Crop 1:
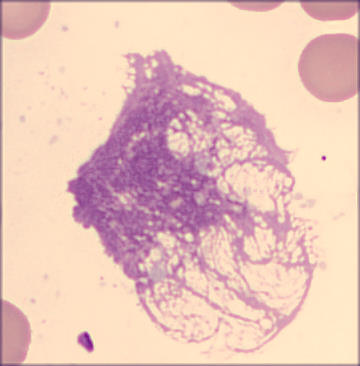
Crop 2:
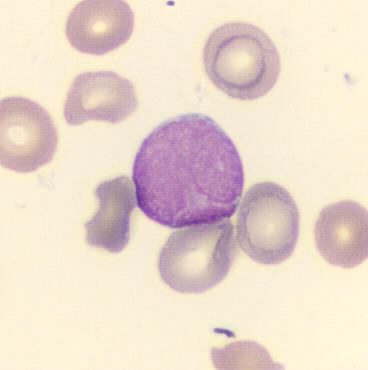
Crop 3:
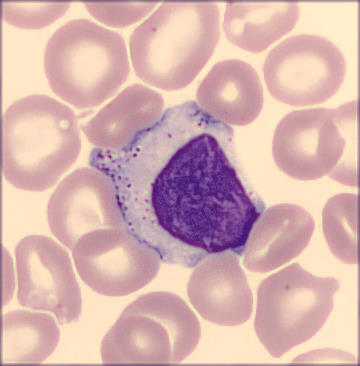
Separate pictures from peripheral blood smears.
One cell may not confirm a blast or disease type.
Crop 1: lysed cell
Crop 2: lymphoblast
Crop 3: large granular lymphocyte